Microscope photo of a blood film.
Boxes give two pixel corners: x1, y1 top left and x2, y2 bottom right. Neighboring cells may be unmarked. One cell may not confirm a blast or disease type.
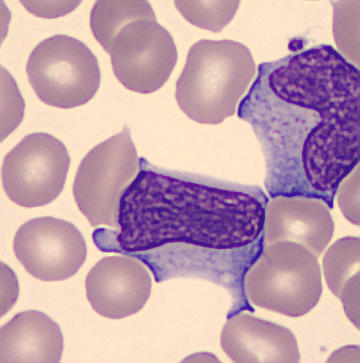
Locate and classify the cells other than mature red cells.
Hyperbasophilic/activated lymphocyte: x1=115 y1=162 x2=264 y2=286
Hyperbasophilic/activated lymphocyte: x1=236 y1=35 x2=338 y2=212